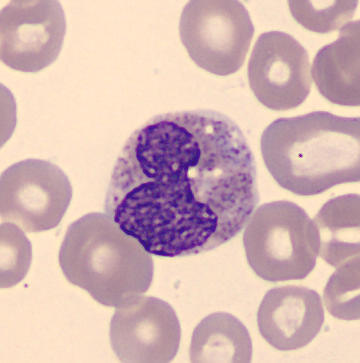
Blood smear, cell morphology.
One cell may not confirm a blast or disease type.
Metamyelocyte.